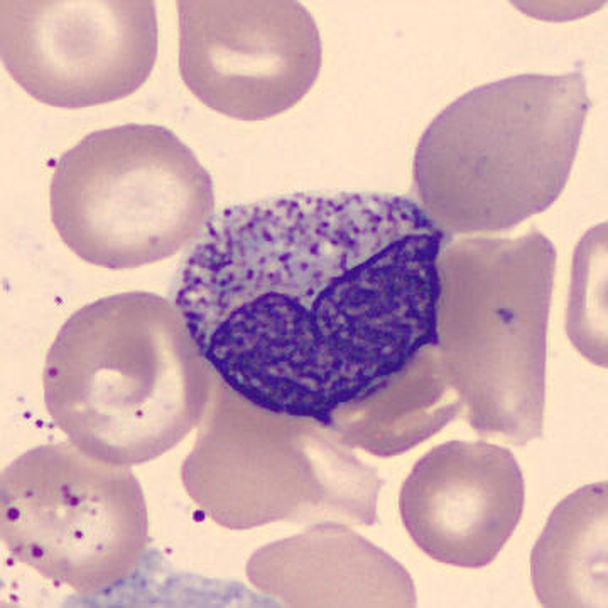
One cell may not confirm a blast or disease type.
Microscope photo of a blood film.
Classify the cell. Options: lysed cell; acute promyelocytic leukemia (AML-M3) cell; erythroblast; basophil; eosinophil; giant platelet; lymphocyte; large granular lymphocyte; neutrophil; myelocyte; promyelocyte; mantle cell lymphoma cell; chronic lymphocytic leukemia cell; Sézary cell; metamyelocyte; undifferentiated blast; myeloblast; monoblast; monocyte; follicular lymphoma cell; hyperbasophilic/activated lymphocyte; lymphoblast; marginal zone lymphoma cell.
Metamyelocyte.